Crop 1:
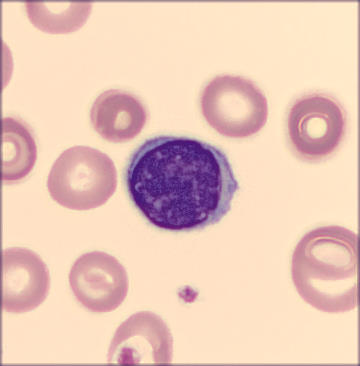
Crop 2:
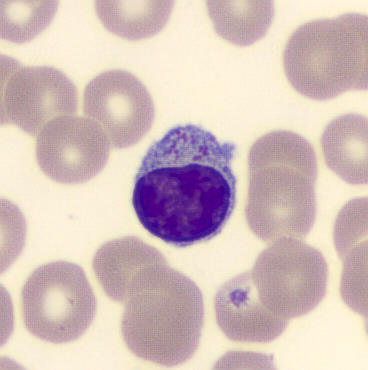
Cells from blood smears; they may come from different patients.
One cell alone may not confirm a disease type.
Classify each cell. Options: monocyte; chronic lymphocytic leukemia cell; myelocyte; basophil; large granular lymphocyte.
Crop 1: chronic lymphocytic leukemia cell
Crop 2: large granular lymphocyte